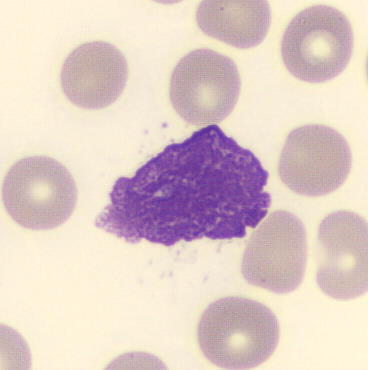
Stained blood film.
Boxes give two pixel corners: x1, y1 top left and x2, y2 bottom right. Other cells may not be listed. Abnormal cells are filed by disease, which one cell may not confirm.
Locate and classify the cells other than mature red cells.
Lysed cell: x1=93 y1=124 x2=270 y2=251